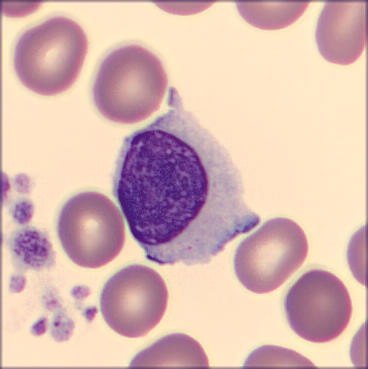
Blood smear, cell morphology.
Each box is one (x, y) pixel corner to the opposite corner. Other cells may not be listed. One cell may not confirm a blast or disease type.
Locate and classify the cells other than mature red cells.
Hyperbasophilic/activated lymphocyte: (108, 106) to (253, 267)